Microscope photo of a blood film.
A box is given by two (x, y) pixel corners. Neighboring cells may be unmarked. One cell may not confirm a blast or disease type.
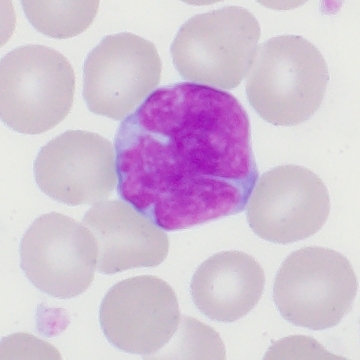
Follicular lymphoma cell: (112, 79)-(260, 232)